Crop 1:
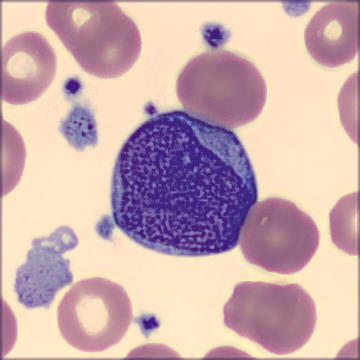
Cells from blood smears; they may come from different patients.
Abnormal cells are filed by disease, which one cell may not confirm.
Myeloblast.
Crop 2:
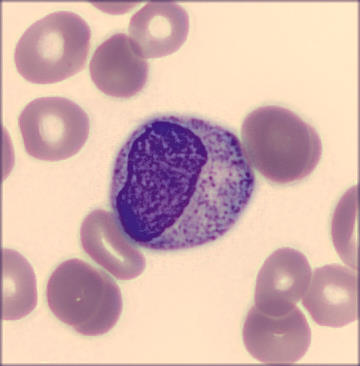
Metamyelocyte.
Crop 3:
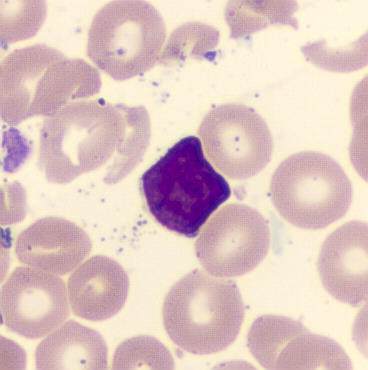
Follicular lymphoma cell.
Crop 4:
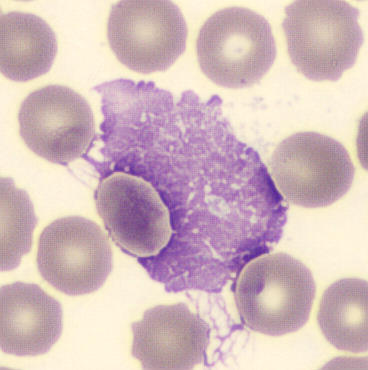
Lysed cell.
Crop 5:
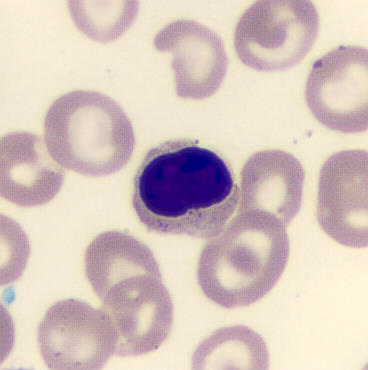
Erythroblast.
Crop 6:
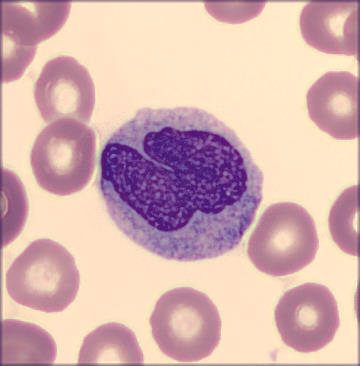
Monocyte.